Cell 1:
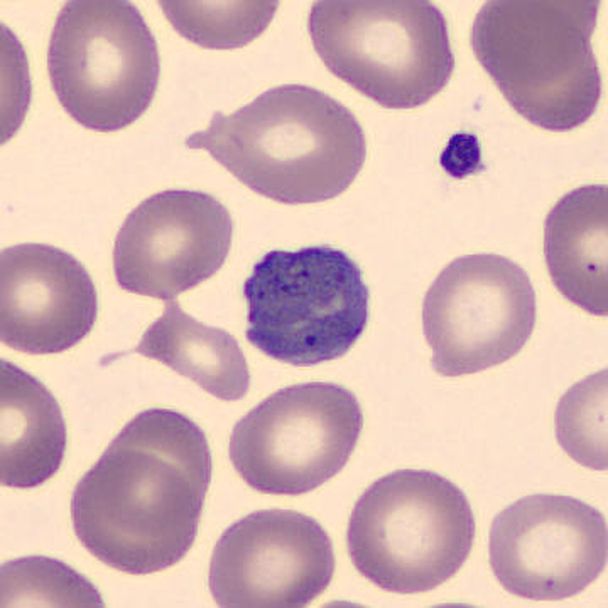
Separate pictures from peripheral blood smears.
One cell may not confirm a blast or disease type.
Giant platelet.
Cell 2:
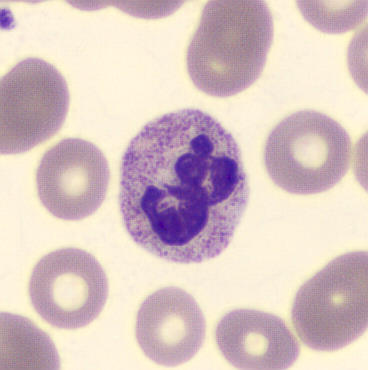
Neutrophil.